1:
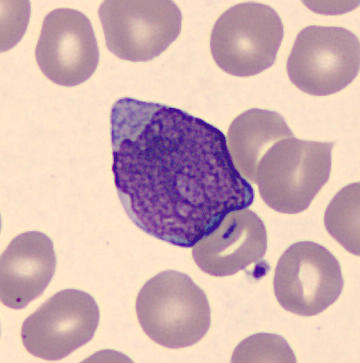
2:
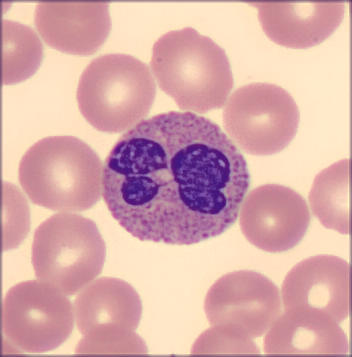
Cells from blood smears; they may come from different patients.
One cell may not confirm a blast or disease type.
1: lymphoblast
2: eosinophil